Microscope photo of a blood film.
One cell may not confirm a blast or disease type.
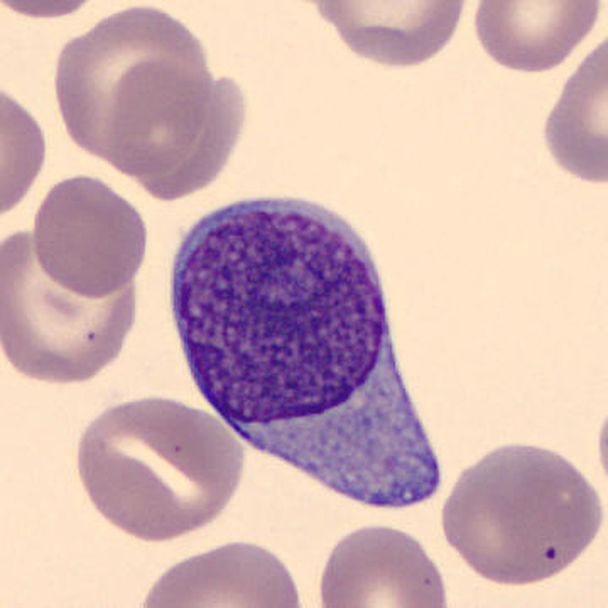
Classified as a myeloblast.